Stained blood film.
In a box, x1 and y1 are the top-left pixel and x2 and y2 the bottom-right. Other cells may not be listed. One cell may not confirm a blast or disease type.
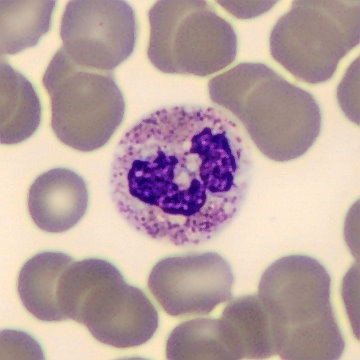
Neutrophil: x1=107 y1=100 x2=254 y2=248